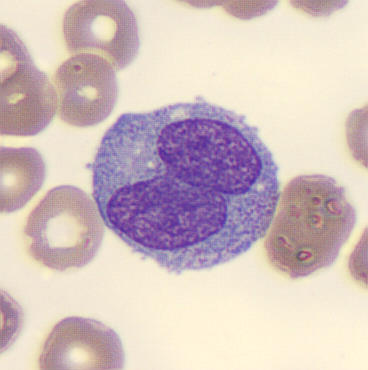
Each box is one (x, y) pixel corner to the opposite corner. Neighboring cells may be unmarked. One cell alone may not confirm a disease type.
Blood smear, cell morphology.
Monoblast: (86, 96) to (283, 276)